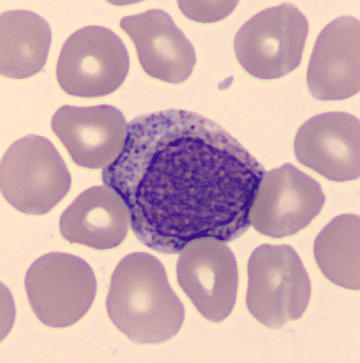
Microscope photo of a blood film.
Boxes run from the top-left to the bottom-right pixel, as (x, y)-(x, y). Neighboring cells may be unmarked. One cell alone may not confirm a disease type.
(102, 106)-(265, 254): myelocyte